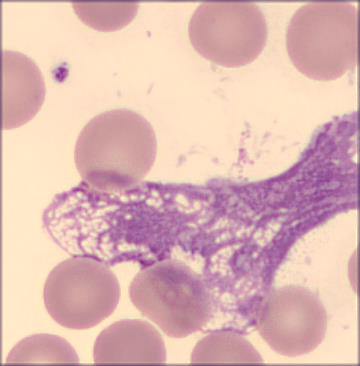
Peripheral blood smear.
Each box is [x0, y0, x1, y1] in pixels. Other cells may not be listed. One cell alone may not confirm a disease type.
[23, 110, 347, 290]: lysed cell